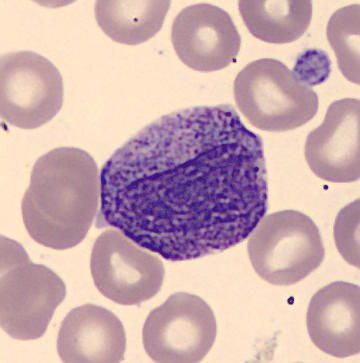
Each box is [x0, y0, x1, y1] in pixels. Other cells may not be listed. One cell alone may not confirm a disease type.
Microscope photo of a blood film.
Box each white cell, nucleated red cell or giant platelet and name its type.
Promyelocyte: [97, 103, 270, 263]